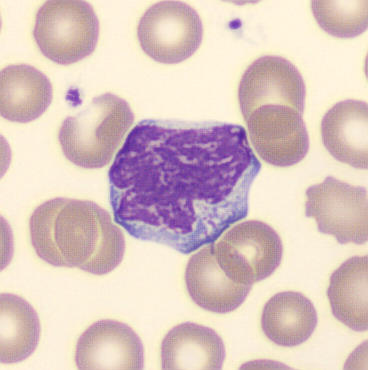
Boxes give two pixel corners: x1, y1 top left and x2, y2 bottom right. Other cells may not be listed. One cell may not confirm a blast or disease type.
Microscope photo of a blood film.
Hyperbasophilic/activated lymphocyte: x1=105 y1=110 x2=260 y2=257